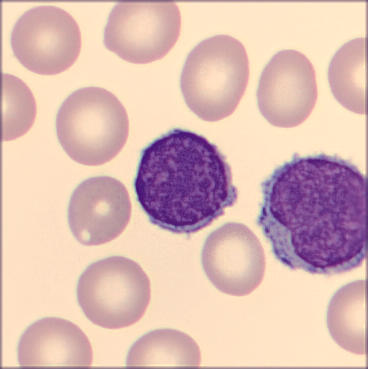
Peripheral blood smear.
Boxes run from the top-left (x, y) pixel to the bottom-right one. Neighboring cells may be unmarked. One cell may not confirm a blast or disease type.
(132, 126) to (234, 236): marginal zone lymphoma cell